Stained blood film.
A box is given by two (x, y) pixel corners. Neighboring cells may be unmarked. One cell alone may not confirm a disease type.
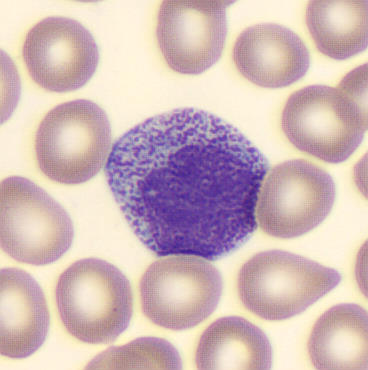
Promyelocyte: (103, 102)-(272, 263)